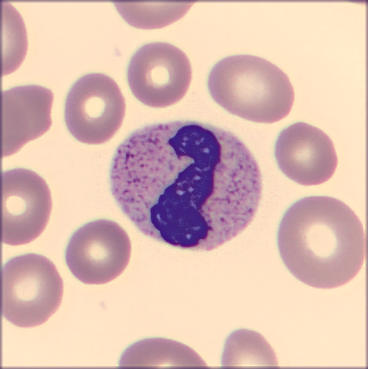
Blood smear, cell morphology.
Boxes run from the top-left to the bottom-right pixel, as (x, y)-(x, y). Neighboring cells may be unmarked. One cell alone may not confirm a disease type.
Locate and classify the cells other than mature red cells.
Neutrophil: (107, 118)-(262, 253)